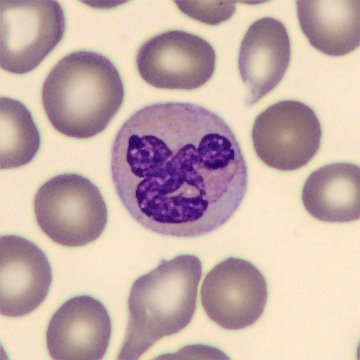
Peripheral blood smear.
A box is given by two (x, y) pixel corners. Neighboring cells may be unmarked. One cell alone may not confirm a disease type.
Neutrophil: (107, 98)-(250, 240)